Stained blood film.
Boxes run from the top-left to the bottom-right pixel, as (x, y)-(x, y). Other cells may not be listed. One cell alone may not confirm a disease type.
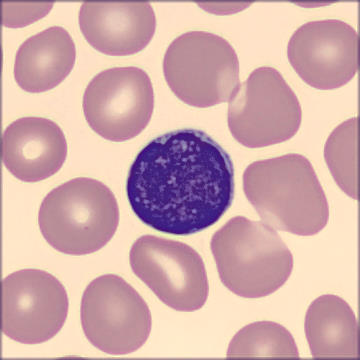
Chronic lymphocytic leukemia cell: (125, 126)-(236, 235)